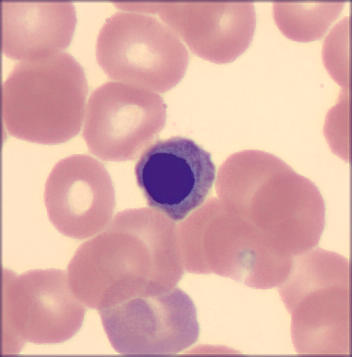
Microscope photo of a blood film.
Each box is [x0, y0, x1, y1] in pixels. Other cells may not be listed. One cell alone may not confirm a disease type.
Erythroblast: [134, 136, 217, 218]